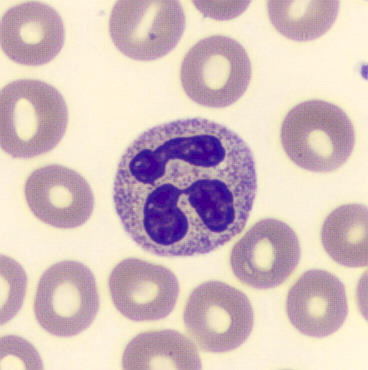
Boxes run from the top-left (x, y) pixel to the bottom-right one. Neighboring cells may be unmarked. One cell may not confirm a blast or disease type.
Stained blood film.
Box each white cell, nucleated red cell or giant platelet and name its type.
Neutrophil: (110, 115) to (260, 261)